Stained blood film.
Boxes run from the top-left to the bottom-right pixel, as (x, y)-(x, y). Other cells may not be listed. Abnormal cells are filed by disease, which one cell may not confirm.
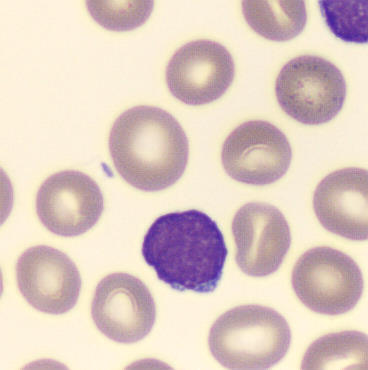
Follicular lymphoma cell: (140, 207)-(229, 295)